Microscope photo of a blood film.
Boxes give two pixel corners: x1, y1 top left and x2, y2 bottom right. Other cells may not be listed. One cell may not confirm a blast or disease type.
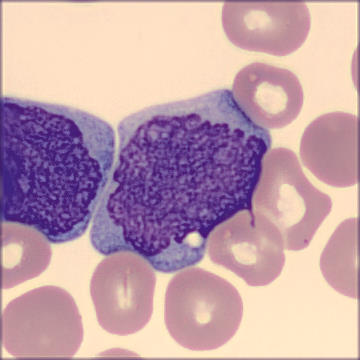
x1=1 y1=95 x2=115 y2=246: undifferentiated blast
x1=91 y1=90 x2=269 y2=275: undifferentiated blast